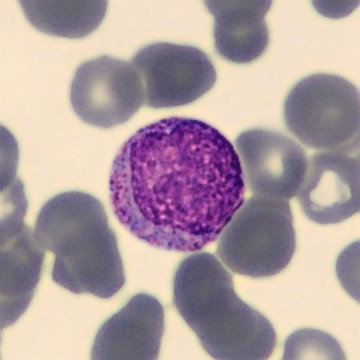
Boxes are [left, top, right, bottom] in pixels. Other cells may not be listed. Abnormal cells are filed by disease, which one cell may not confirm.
Peripheral blood smear.
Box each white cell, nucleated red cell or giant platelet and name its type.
Myelocyte: [105, 116, 245, 253]